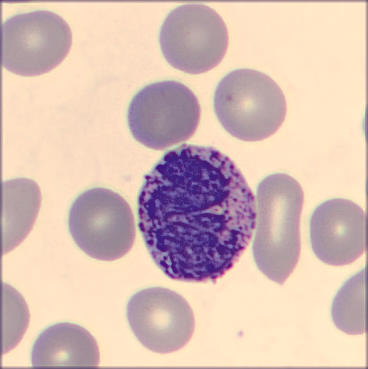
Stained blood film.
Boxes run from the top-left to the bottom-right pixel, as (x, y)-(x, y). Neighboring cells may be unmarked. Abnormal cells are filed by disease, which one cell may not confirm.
(134, 141)-(256, 284): basophil